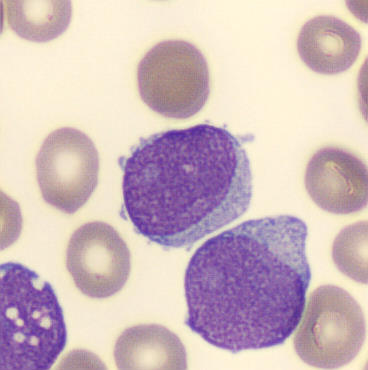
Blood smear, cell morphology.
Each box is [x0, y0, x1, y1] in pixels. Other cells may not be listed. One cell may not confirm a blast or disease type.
[0, 256, 68, 367]: undifferentiated blast
[118, 120, 256, 252]: undifferentiated blast
[181, 213, 311, 354]: undifferentiated blast
3 cells are marked: undifferentiated blast (3).